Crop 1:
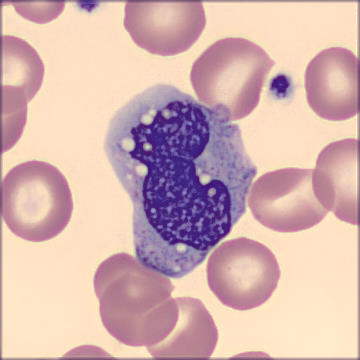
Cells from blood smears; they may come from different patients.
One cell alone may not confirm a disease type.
Monocyte.
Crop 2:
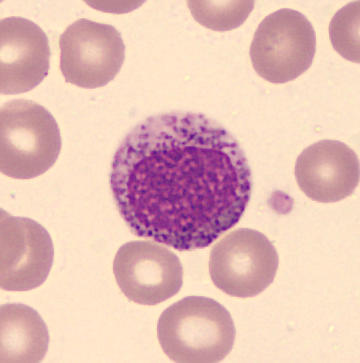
Myelocyte.
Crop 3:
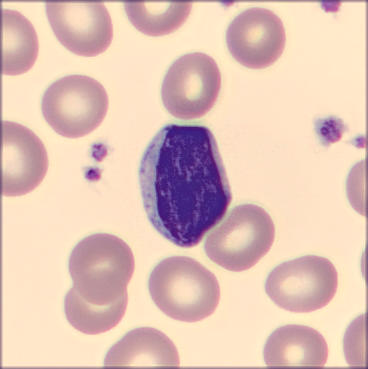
Chronic lymphocytic leukemia cell.
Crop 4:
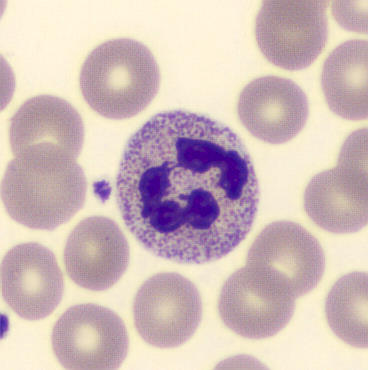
Neutrophil.
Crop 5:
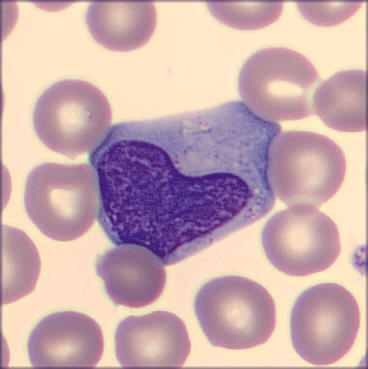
Hyperbasophilic/activated lymphocyte.
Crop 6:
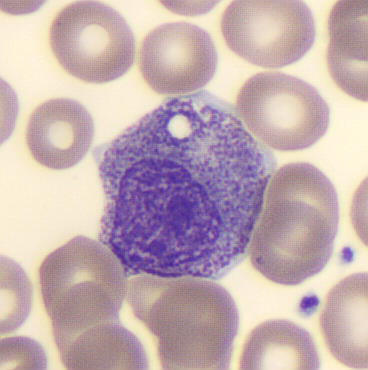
Promyelocyte.